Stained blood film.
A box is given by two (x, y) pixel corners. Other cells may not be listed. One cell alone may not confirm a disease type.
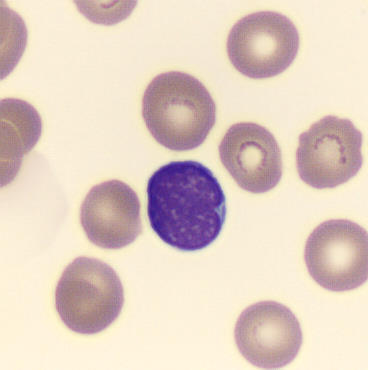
(144, 155)-(229, 254): follicular lymphoma cell